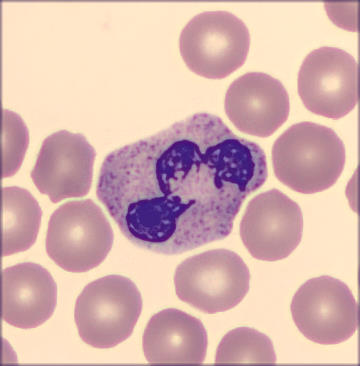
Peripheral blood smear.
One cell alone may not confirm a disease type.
Classified as a neutrophil.